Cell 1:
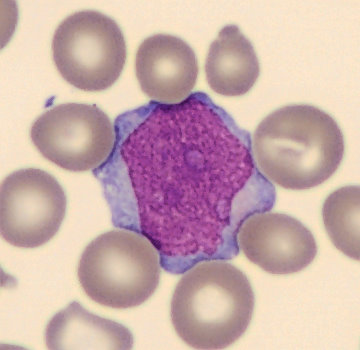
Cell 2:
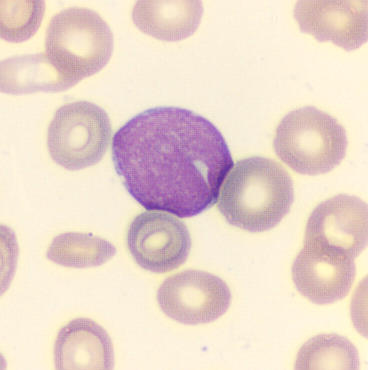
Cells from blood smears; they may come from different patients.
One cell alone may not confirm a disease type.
Cell 1: undifferentiated blast
Cell 2: lymphoblast